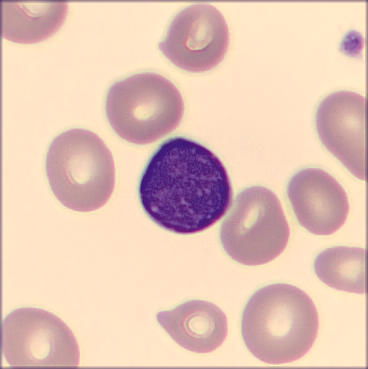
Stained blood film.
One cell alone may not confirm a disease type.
Classified as a lymphoblast.